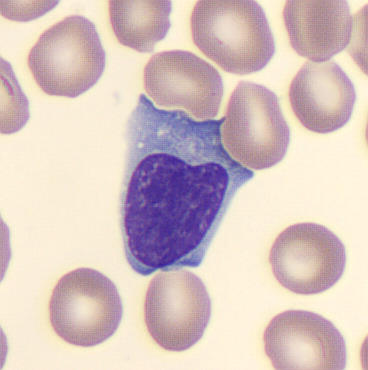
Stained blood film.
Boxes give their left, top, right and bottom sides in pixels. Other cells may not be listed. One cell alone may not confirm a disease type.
Hyperbasophilic/activated lymphocyte: left=115, top=96, right=253, bottom=279